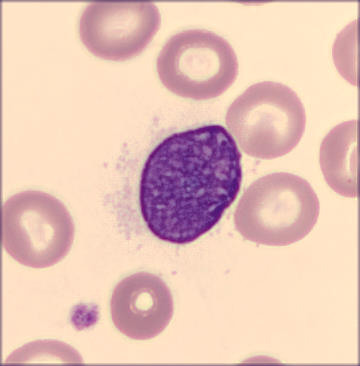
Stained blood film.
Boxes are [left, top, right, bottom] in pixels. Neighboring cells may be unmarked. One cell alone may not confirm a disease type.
[137, 123, 240, 246]: lysed cell